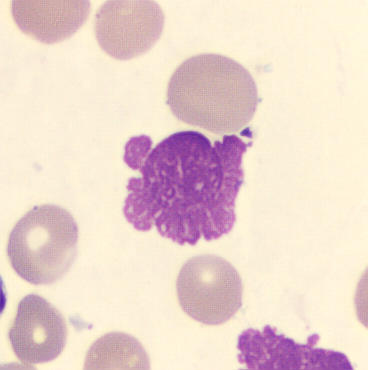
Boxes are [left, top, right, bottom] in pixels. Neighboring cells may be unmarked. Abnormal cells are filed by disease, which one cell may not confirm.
Microscope photo of a blood film.
Lysed cell: [122, 128, 252, 249]